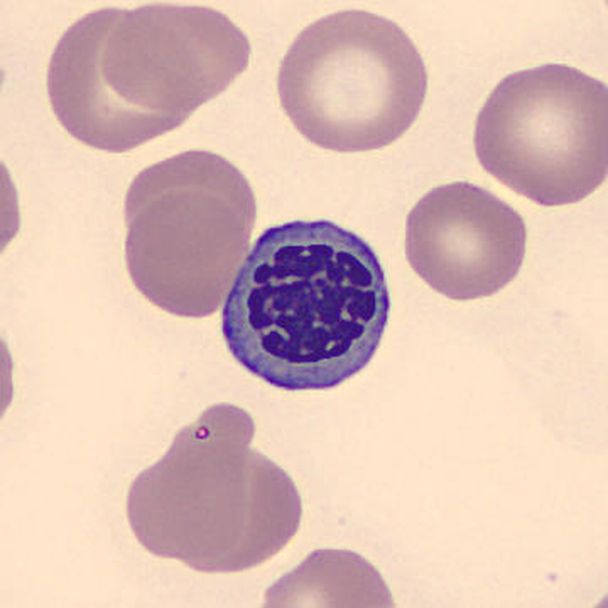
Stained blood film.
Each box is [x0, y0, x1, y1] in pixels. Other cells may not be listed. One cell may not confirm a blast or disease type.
Erythroblast: [221, 215, 394, 394]